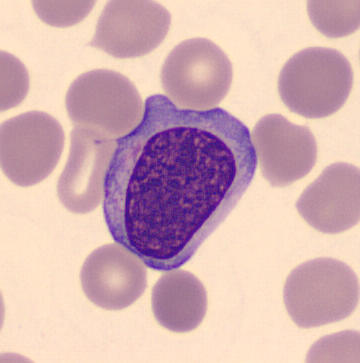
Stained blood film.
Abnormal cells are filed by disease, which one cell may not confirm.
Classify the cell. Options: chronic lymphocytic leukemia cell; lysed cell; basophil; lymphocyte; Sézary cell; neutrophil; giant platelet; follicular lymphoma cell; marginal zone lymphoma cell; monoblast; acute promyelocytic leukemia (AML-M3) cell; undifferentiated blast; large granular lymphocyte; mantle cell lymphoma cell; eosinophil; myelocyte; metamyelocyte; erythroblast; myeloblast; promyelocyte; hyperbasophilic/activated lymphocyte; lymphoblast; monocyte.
The cell is a hyperbasophilic/activated lymphocyte.